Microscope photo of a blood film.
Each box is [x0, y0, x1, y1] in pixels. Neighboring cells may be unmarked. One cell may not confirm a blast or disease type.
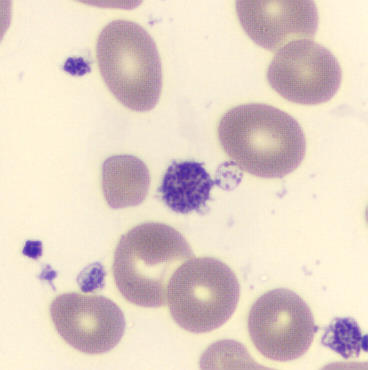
Giant platelet: [155, 157, 214, 215]